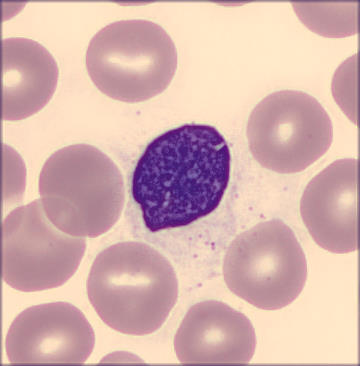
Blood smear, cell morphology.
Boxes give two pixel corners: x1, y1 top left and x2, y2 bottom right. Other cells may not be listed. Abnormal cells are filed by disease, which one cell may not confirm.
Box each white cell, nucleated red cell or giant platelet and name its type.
Lysed cell: x1=130 y1=121 x2=232 y2=234